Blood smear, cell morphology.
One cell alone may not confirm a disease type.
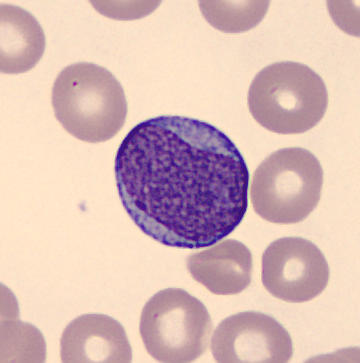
The cell is a myeloblast.